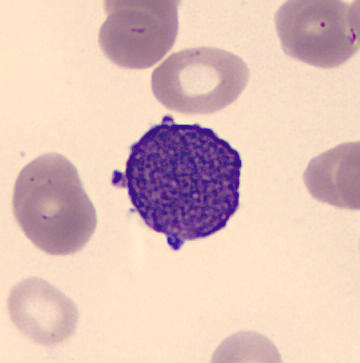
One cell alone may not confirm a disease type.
Stained blood film.
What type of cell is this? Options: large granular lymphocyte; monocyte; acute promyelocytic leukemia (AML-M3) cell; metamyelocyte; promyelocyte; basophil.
This is an acute promyelocytic leukemia (AML-M3) cell.